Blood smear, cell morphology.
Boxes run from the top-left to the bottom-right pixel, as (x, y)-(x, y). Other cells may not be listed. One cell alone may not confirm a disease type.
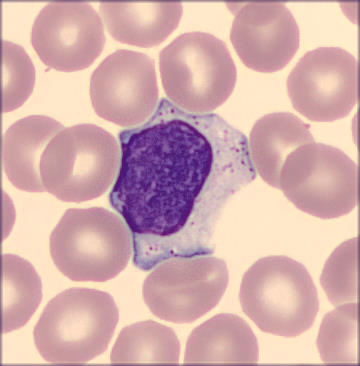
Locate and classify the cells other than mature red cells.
Large granular lymphocyte: (108, 98)-(253, 276)